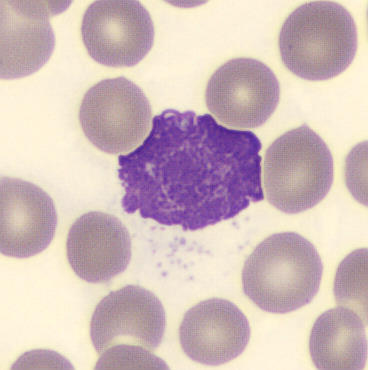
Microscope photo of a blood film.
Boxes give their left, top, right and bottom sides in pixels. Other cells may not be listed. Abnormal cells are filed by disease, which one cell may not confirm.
Lysed cell: left=116, top=105, right=265, bottom=233